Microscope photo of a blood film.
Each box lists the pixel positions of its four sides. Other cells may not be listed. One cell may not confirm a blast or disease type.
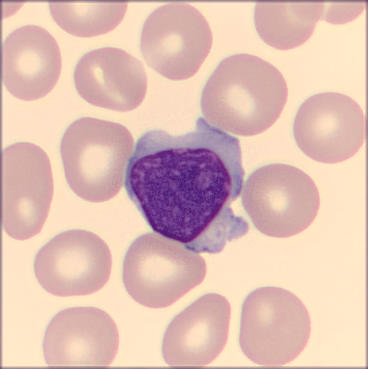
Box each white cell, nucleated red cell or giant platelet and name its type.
Lymphocyte: left=123, top=121, right=247, bottom=254